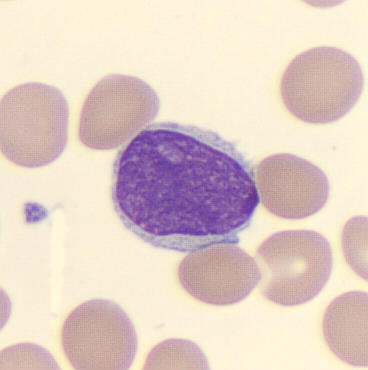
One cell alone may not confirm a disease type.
Peripheral blood smear.
Mantle cell lymphoma cell.